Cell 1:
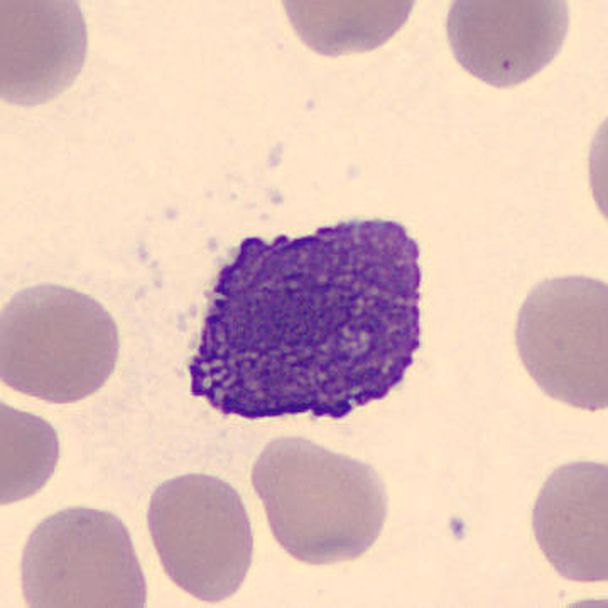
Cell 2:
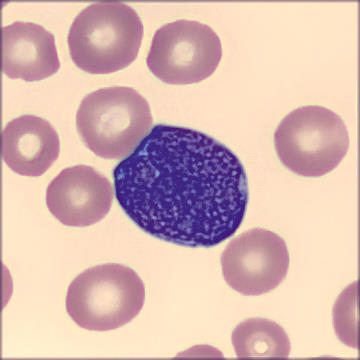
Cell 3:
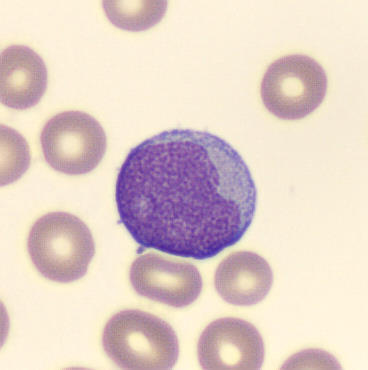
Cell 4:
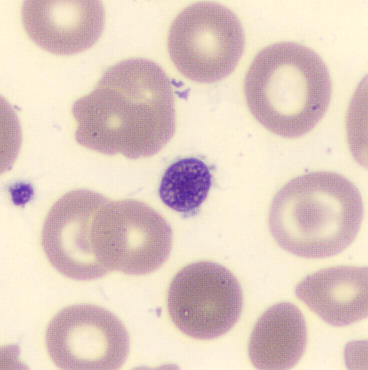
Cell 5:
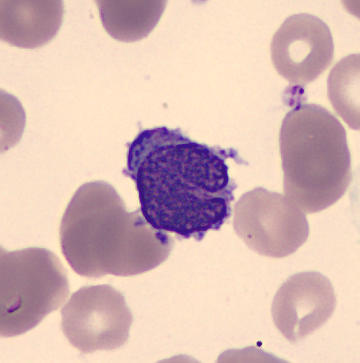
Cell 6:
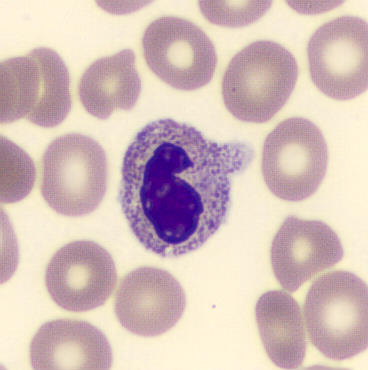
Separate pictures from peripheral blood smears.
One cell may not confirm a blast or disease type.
Cell 1: lysed cell
Cell 2: undifferentiated blast
Cell 3: undifferentiated blast
Cell 4: giant platelet
Cell 5: acute promyelocytic leukemia (AML-M3) cell
Cell 6: neutrophil